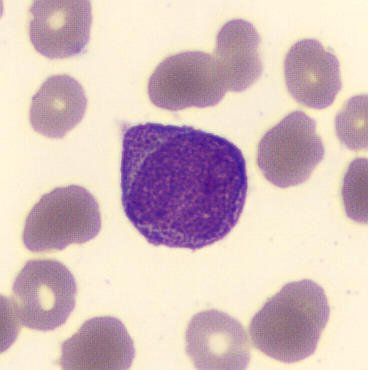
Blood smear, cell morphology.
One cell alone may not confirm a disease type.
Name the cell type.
The cell is an acute promyelocytic leukemia (AML-M3) cell.